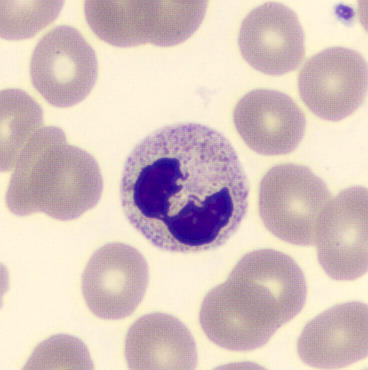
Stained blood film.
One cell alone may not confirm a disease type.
The cell is a neutrophil.